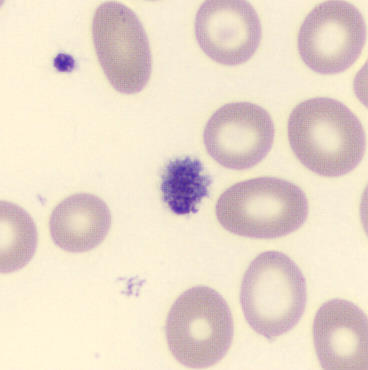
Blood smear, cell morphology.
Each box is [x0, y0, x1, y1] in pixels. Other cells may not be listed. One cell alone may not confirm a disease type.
[155, 155, 212, 218]: giant platelet